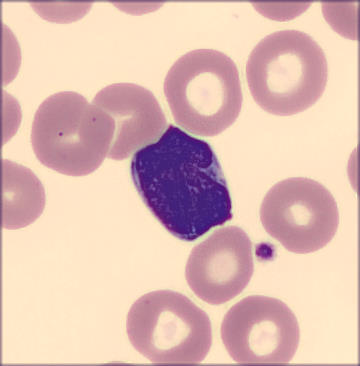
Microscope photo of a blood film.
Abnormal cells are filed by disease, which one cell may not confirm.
Cell type: follicular lymphoma cell.